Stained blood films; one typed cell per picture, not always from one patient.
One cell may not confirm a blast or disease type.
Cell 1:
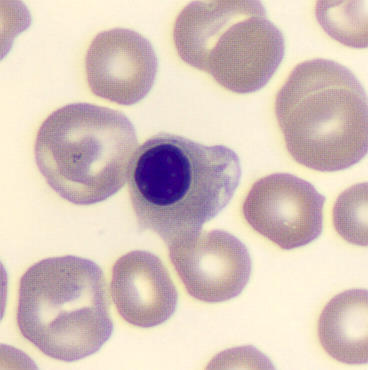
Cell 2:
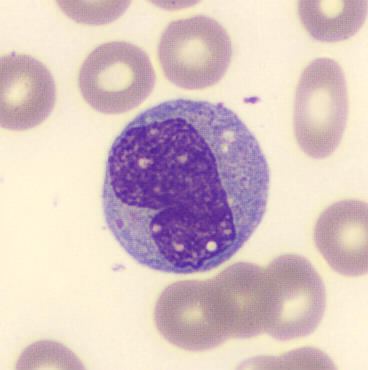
Cell 1: erythroblast
Cell 2: monocyte